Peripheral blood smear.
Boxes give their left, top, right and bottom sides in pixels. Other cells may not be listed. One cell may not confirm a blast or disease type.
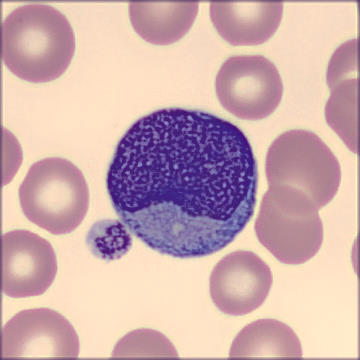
Myeloblast: left=105, top=105, right=260, bottom=260